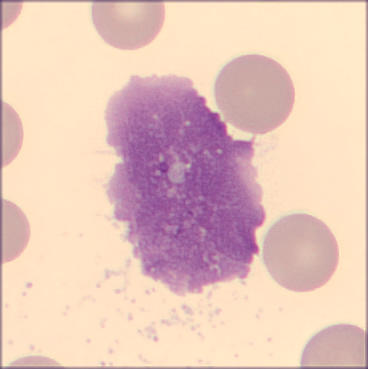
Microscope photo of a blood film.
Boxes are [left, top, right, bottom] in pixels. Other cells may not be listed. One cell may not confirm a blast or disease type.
[104, 69, 263, 297]: lysed cell